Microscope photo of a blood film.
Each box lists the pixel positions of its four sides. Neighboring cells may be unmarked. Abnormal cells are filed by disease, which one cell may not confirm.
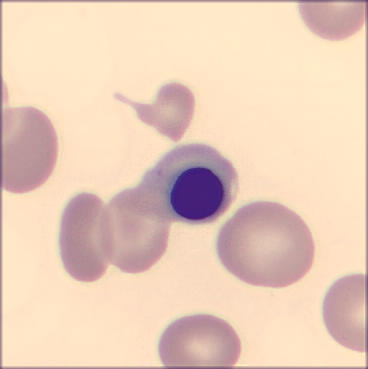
Erythroblast: left=139, top=141, right=237, bottom=224